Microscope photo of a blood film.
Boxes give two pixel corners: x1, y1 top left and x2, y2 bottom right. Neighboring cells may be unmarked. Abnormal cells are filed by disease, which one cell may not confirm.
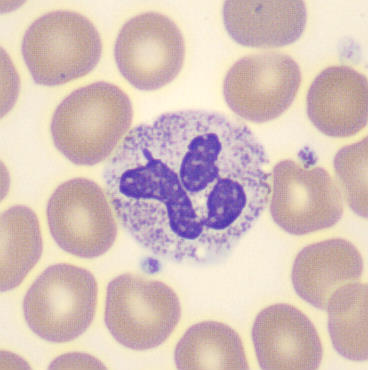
x1=102 y1=105 x2=274 y2=269: neutrophil